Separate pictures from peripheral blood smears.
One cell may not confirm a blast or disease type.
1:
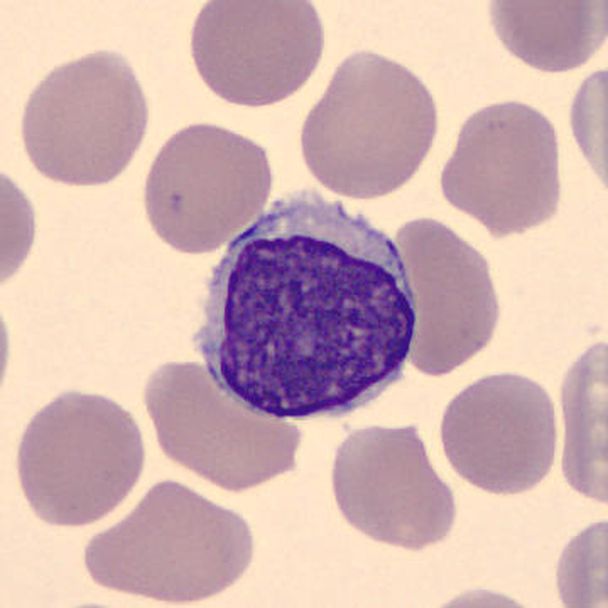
Lymphocyte.
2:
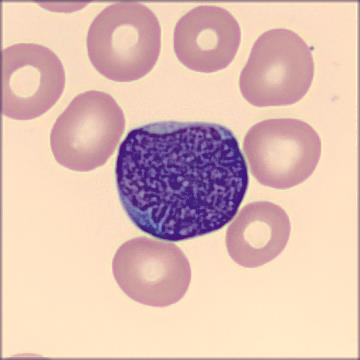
Undifferentiated blast.